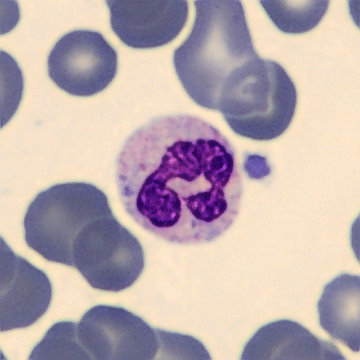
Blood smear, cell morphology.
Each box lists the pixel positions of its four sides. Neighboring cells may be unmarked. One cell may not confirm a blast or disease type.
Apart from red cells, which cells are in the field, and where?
Neutrophil: left=115, top=111, right=244, bottom=248